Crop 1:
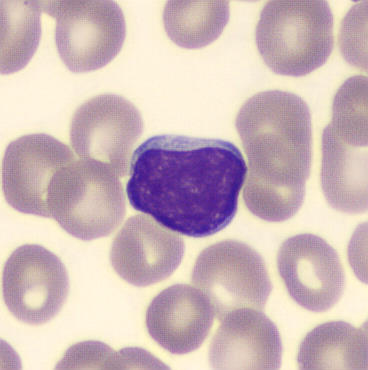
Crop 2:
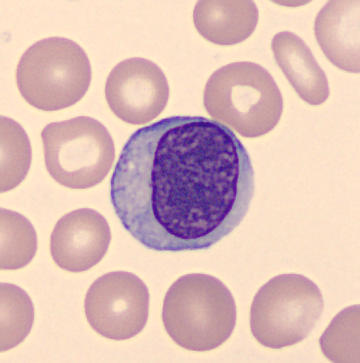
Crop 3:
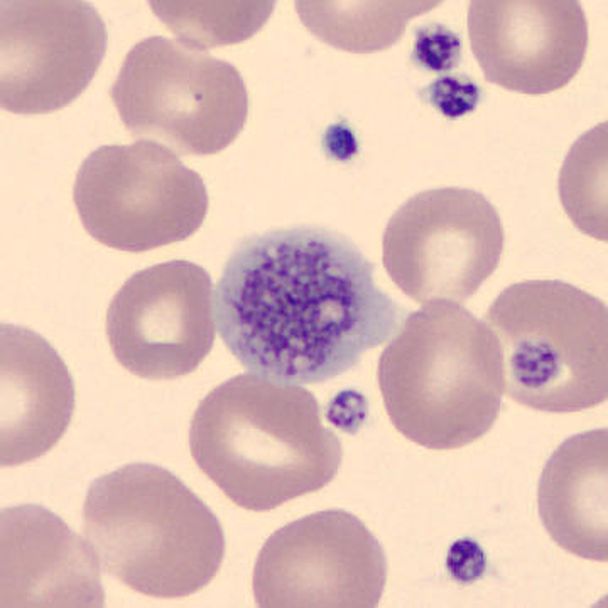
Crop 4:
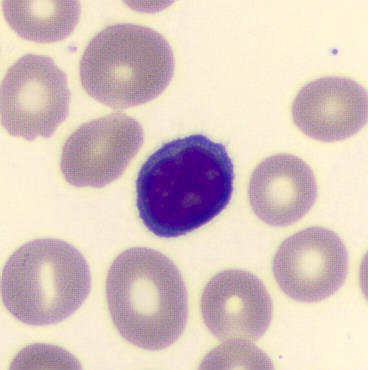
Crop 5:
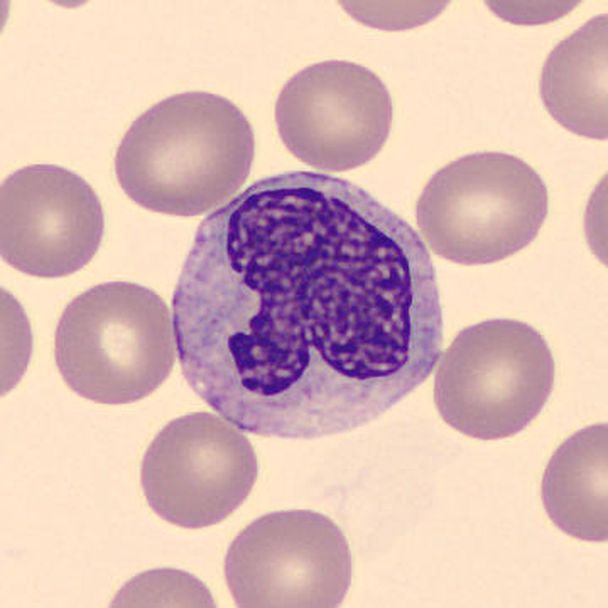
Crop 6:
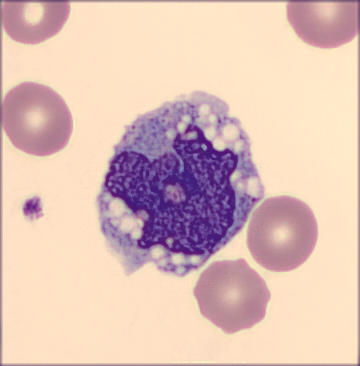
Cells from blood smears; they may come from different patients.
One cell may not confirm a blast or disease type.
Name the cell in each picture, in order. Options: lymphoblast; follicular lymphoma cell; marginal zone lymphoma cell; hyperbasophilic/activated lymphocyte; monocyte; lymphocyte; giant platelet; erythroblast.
Crop 1: marginal zone lymphoma cell
Crop 2: hyperbasophilic/activated lymphocyte
Crop 3: giant platelet
Crop 4: lymphocyte
Crop 5: monocyte
Crop 6: monocyte